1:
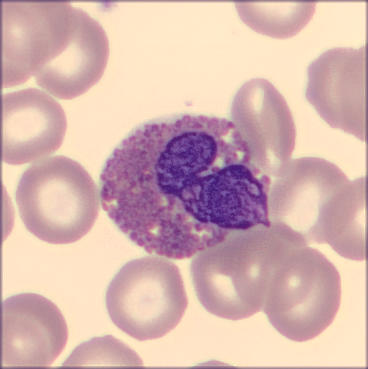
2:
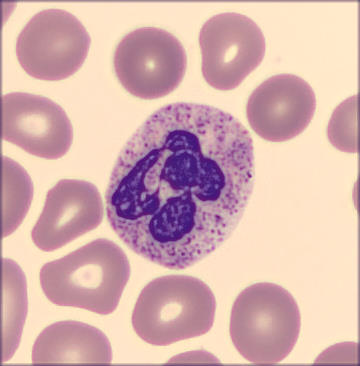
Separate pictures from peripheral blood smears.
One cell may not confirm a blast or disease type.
1: eosinophil
2: neutrophil